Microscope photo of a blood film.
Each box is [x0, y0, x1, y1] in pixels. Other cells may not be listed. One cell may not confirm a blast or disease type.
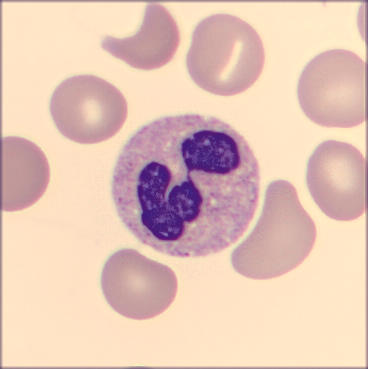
[86, 110, 238, 261]: hyperbasophilic/activated lymphocyte